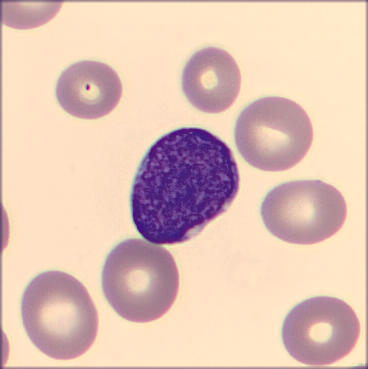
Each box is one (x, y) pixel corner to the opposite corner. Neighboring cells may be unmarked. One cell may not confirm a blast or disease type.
Peripheral blood smear.
Lymphoblast: (128, 125) to (240, 244)